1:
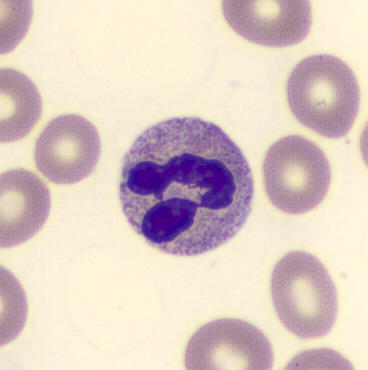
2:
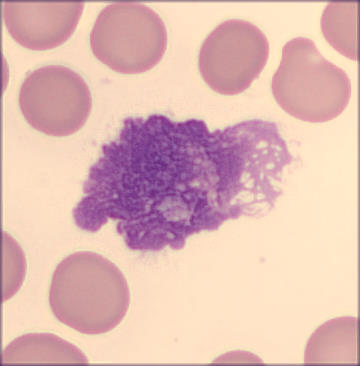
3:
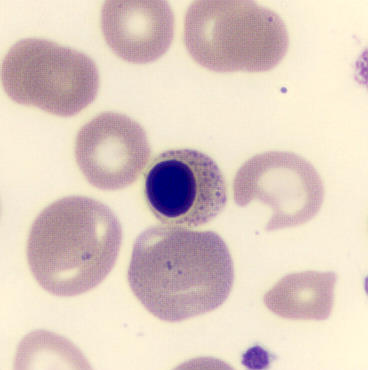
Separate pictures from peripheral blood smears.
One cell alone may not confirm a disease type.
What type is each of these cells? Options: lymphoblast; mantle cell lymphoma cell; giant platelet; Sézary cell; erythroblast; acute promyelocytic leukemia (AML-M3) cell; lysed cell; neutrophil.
1: neutrophil
2: lysed cell
3: erythroblast